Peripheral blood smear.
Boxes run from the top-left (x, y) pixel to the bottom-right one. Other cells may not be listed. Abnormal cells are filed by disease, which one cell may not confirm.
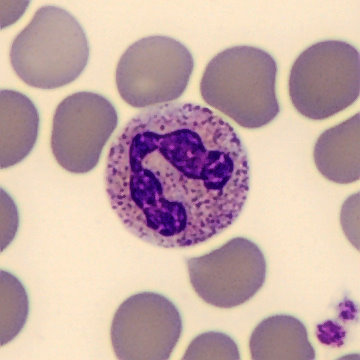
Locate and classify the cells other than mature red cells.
Neutrophil: (100, 99) to (253, 251)